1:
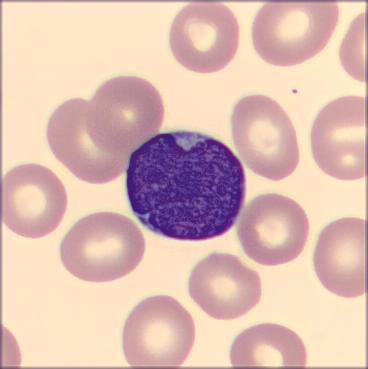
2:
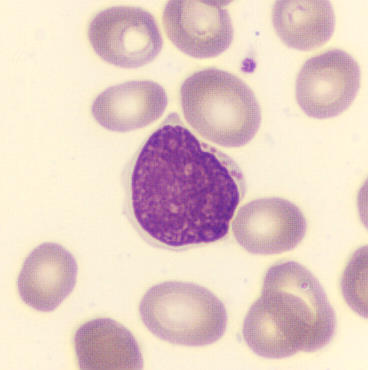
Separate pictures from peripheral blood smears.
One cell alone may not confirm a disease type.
1: lymphoblast
2: lymphoblast